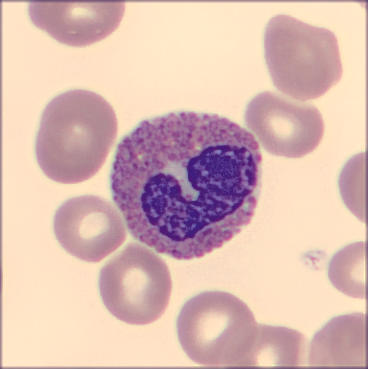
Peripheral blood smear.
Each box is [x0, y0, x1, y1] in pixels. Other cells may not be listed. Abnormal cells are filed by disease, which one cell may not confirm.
Eosinophil: [108, 106, 263, 259]